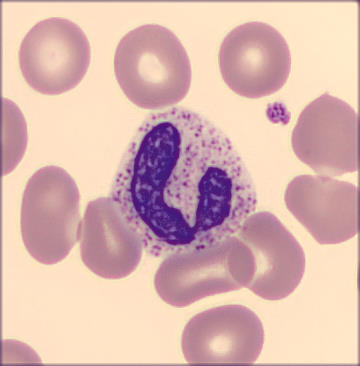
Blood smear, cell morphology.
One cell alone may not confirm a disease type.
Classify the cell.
This is a neutrophil.